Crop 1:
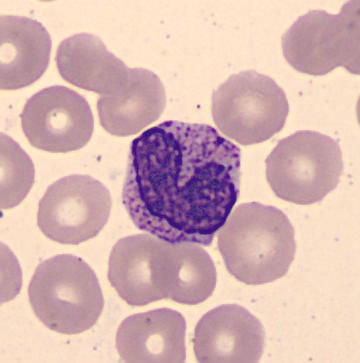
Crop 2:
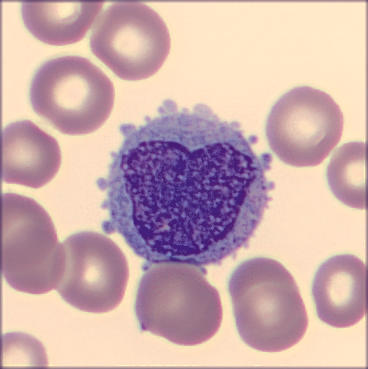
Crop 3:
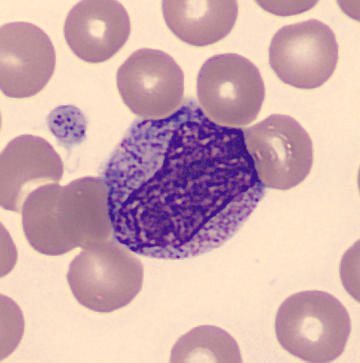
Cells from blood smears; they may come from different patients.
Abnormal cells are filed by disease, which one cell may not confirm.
Crop 1: metamyelocyte
Crop 2: monocyte
Crop 3: myelocyte